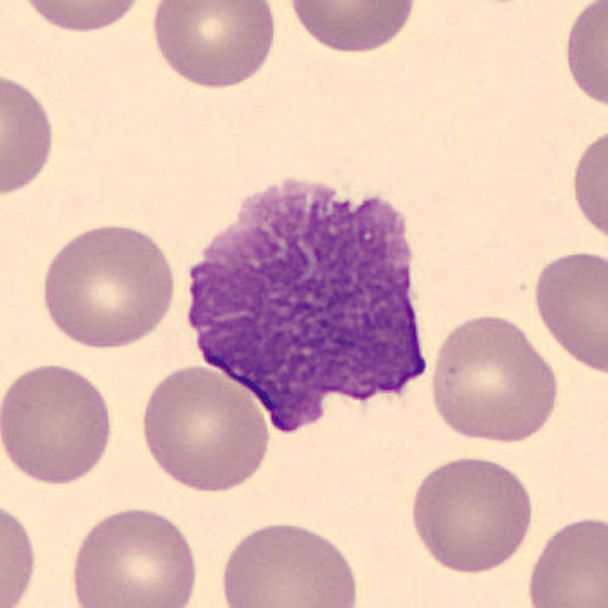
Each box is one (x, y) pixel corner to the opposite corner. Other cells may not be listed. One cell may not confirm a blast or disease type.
Peripheral blood smear.
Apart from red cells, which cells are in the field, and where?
Lysed cell: (188, 175) to (425, 429)